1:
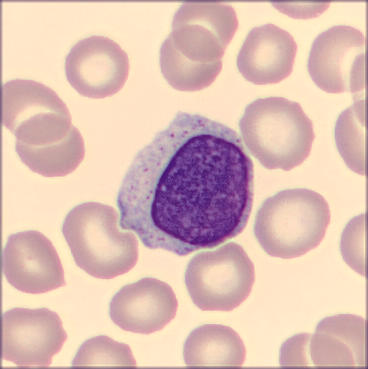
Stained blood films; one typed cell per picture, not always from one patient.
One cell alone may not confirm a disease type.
Large granular lymphocyte.
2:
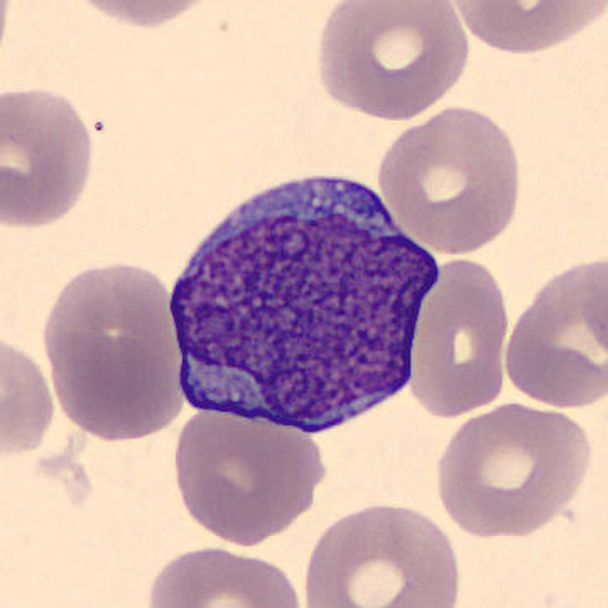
Myeloblast.
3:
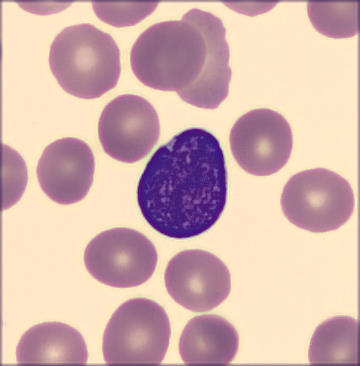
Follicular lymphoma cell.
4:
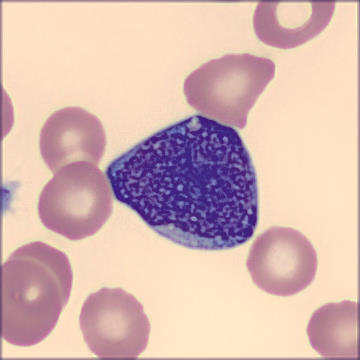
Undifferentiated blast.